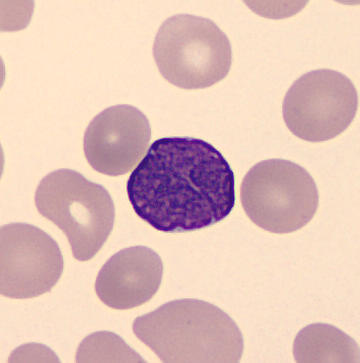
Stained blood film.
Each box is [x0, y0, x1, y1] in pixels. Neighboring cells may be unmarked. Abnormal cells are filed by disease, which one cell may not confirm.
Follicular lymphoma cell: [126, 135, 236, 235]